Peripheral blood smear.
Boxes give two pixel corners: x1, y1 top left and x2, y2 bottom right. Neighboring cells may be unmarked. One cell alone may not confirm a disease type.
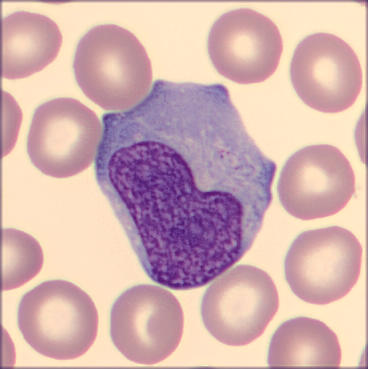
Hyperbasophilic/activated lymphocyte: x1=92 y1=79 x2=270 y2=294